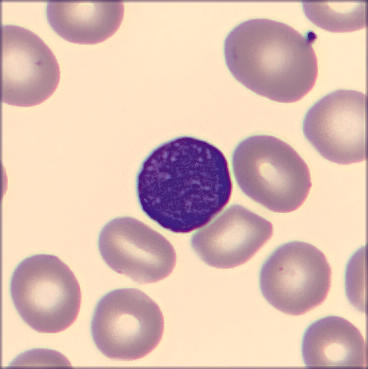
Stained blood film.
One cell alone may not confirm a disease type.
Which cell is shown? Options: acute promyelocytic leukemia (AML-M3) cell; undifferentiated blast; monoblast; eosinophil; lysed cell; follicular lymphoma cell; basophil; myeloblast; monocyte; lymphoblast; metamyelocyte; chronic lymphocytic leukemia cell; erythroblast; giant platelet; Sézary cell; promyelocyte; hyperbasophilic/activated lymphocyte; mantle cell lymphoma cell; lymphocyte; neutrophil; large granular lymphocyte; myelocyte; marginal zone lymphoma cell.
This is a lymphoblast.